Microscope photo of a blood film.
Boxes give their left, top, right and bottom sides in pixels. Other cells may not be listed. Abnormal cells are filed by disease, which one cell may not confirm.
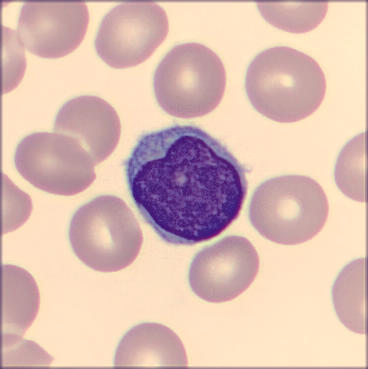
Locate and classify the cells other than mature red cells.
Lymphocyte: left=124, top=122, right=247, bottom=247